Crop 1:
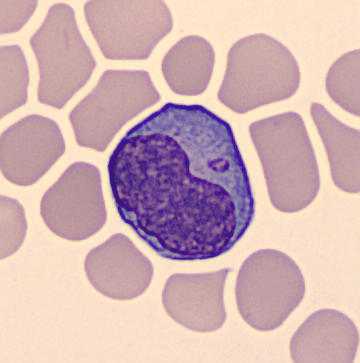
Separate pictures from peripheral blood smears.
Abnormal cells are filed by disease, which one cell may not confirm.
Hyperbasophilic/activated lymphocyte.
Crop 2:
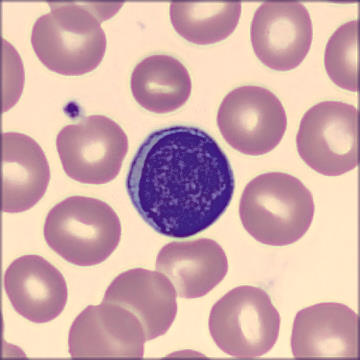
Chronic lymphocytic leukemia cell.
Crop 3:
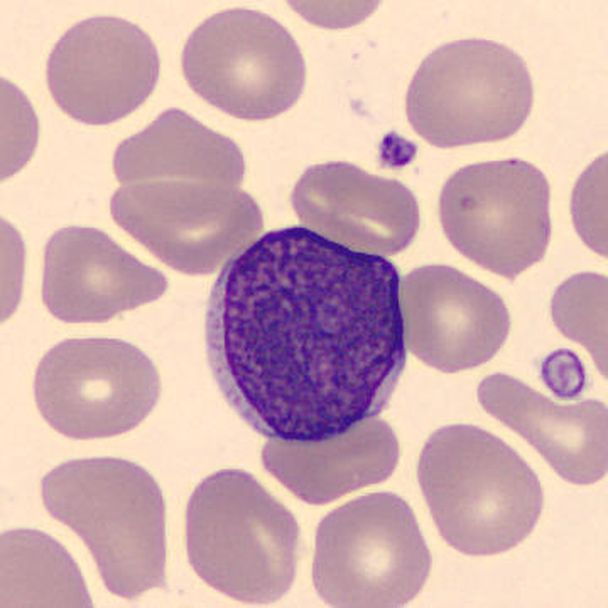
Myeloblast.